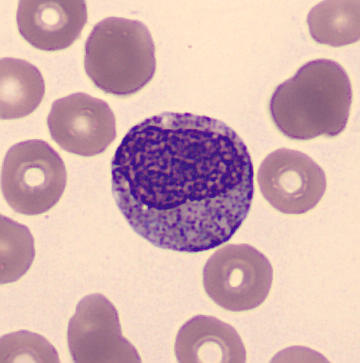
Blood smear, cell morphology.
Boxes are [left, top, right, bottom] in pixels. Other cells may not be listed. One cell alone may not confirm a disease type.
Myelocyte: [109, 106, 255, 254]